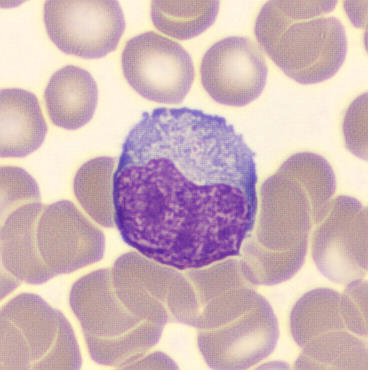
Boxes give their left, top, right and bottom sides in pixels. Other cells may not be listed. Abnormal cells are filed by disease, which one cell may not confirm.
Microscope photo of a blood film.
Hyperbasophilic/activated lymphocyte: left=109, top=103, right=261, bottom=272